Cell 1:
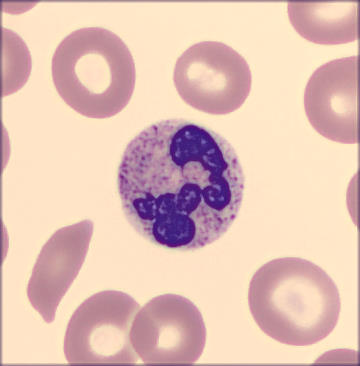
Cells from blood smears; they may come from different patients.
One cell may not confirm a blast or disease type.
Neutrophil.
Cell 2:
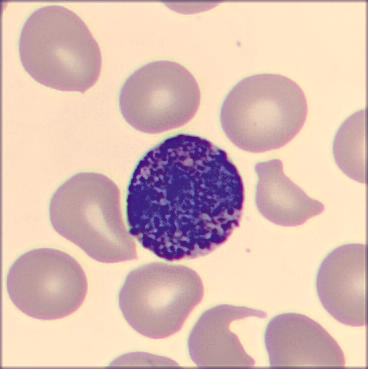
Basophil.
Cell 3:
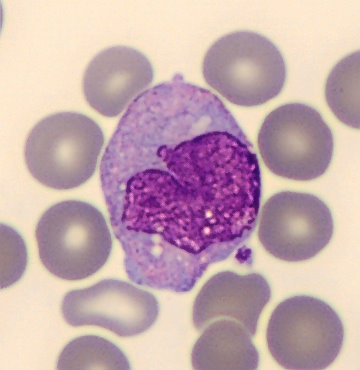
Monocyte.